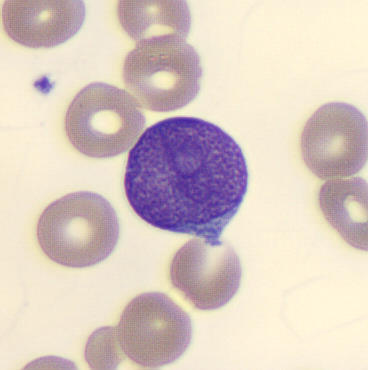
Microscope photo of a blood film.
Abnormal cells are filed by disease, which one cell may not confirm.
Cell type: undifferentiated blast.